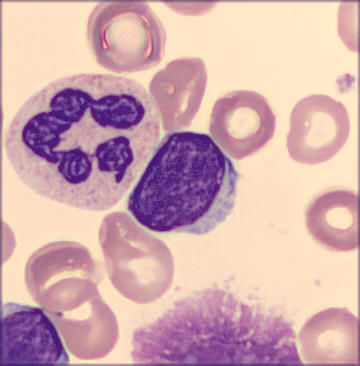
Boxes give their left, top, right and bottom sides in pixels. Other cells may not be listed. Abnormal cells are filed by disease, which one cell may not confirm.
Blood smear, cell morphology.
3 cells are marked: chronic lymphocytic leukemia cell (2) and lysed cell (1).
Chronic lymphocytic leukemia cell: left=0, top=296, right=45, bottom=353
Chronic lymphocytic leukemia cell: left=127, top=131, right=239, bottom=237
Lysed cell: left=135, top=265, right=322, bottom=362